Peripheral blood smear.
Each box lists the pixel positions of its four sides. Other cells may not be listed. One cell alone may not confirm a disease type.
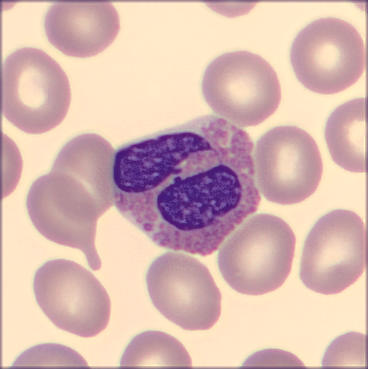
Eosinophil: left=111, top=114, right=261, bottom=257